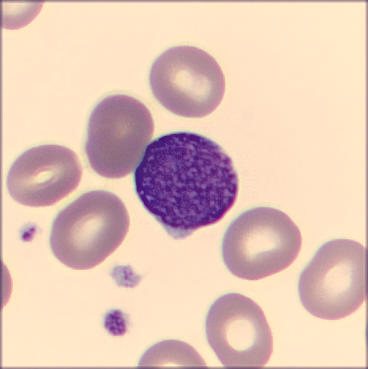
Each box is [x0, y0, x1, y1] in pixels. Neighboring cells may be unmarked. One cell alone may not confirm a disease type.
Blood smear, cell morphology.
Lymphoblast: [132, 128, 239, 239]